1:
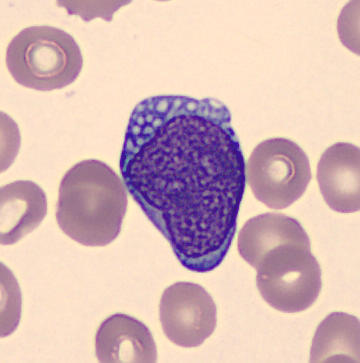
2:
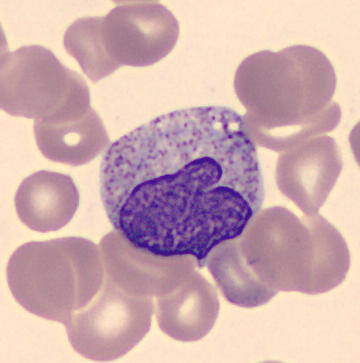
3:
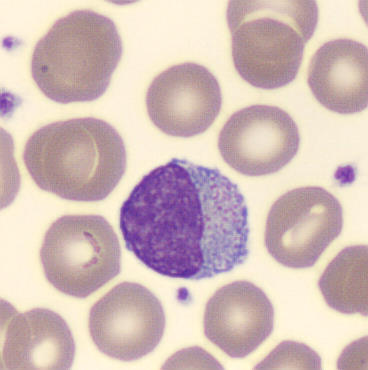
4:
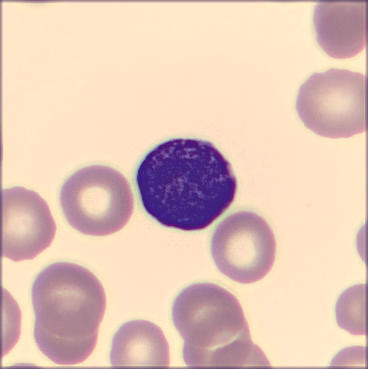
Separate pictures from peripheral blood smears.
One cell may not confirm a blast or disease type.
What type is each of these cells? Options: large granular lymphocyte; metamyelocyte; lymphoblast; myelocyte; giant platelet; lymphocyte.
1: lymphoblast
2: metamyelocyte
3: large granular lymphocyte
4: lymphoblast